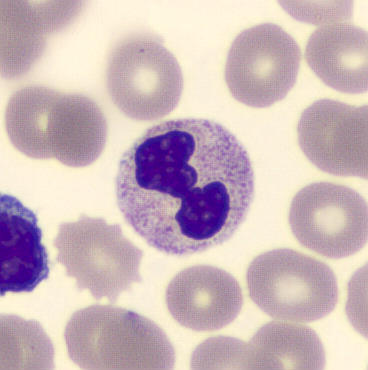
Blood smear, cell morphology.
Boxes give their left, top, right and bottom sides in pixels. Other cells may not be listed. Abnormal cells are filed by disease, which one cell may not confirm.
left=113, top=116, right=257, bottom=259: neutrophil